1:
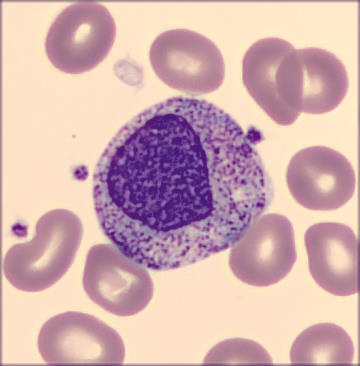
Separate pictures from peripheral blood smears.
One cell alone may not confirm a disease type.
Myelocyte.
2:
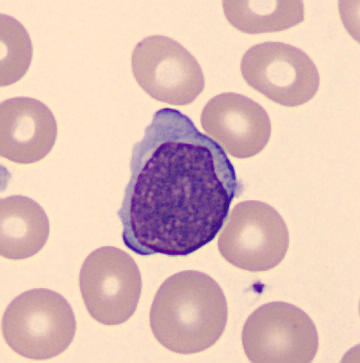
Hyperbasophilic/activated lymphocyte.
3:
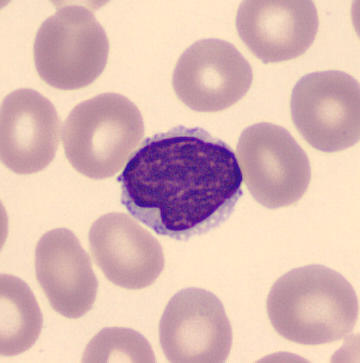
Chronic lymphocytic leukemia cell.
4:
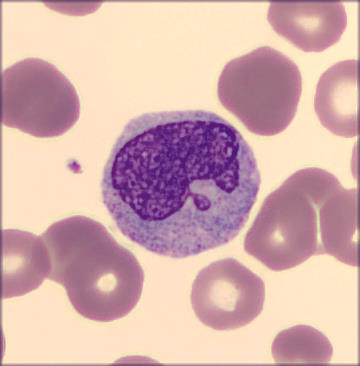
Monocyte.